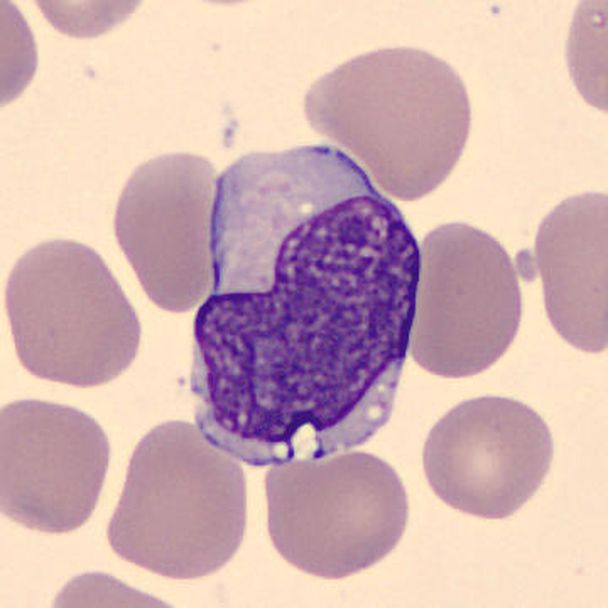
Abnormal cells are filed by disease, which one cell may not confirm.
Stained blood film.
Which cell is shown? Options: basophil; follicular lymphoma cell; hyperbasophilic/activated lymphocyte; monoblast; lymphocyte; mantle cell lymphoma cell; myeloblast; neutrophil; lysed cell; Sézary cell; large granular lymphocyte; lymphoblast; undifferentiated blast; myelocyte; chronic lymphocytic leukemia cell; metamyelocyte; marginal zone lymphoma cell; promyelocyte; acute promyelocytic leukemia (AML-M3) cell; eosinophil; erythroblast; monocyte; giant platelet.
Hyperbasophilic/activated lymphocyte.